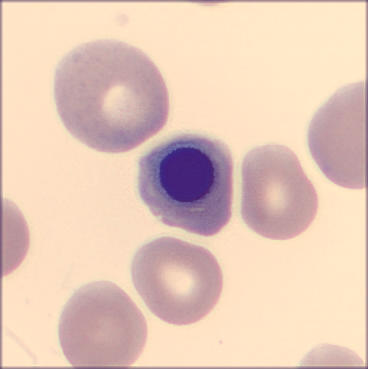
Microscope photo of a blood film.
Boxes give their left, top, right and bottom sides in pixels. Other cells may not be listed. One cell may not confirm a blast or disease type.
Erythroblast: left=136, top=132, right=234, bottom=235